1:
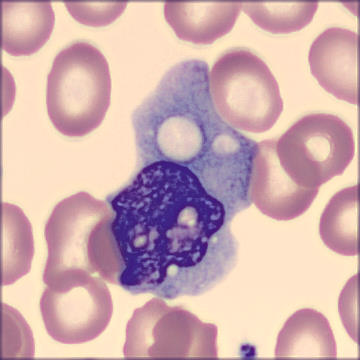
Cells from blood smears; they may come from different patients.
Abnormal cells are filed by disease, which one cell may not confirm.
Monocyte.
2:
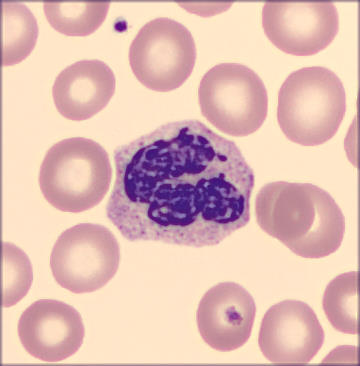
Neutrophil.
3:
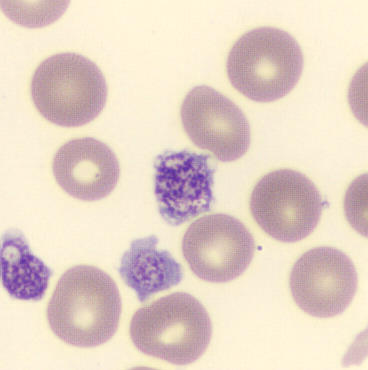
Giant platelet.
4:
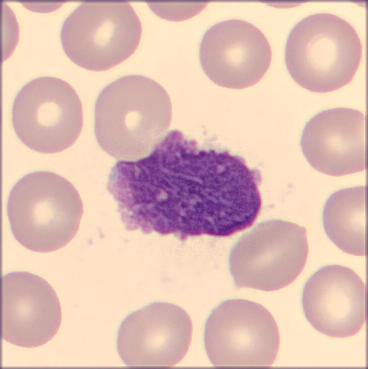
Lysed cell.
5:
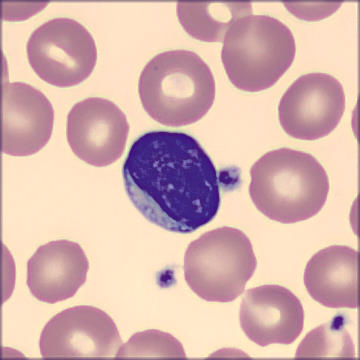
Chronic lymphocytic leukemia cell.
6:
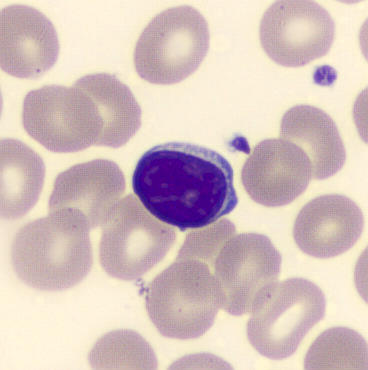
Chronic lymphocytic leukemia cell.